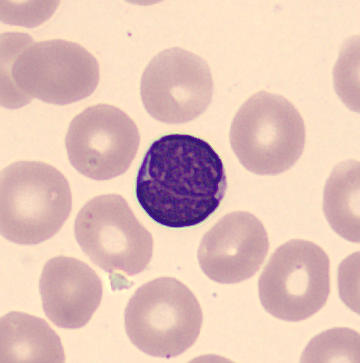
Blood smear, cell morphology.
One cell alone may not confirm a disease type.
Follicular lymphoma cell.